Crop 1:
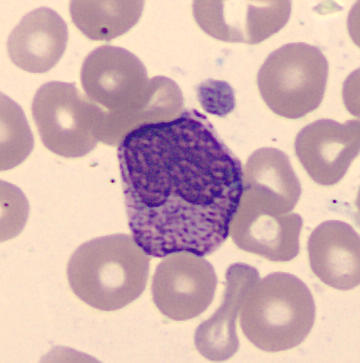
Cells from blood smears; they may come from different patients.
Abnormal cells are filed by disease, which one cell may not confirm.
Metamyelocyte.
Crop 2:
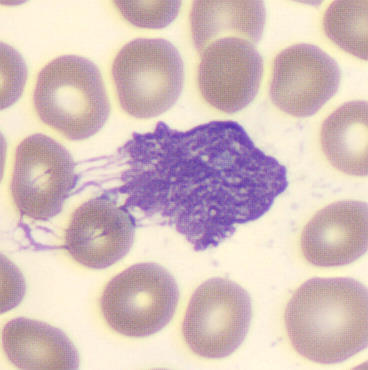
Lysed cell.